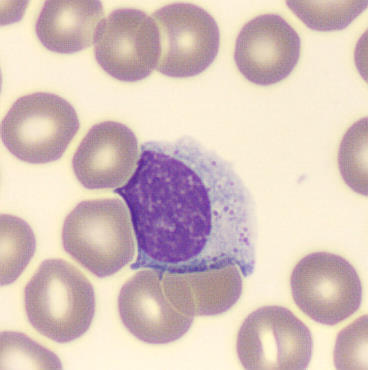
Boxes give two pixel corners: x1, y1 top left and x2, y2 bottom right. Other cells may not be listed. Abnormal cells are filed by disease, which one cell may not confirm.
Stained blood film.
Large granular lymphocyte: x1=115 y1=135 x2=258 y2=291